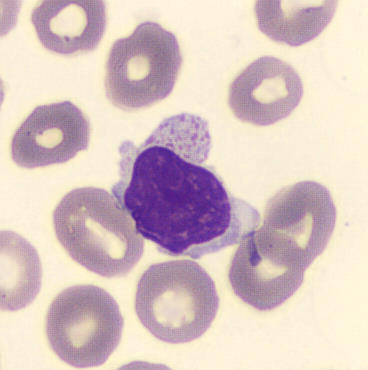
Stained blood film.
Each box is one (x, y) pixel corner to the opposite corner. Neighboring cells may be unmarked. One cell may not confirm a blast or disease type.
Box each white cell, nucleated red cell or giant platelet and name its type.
Large granular lymphocyte: (114, 111) to (241, 260)